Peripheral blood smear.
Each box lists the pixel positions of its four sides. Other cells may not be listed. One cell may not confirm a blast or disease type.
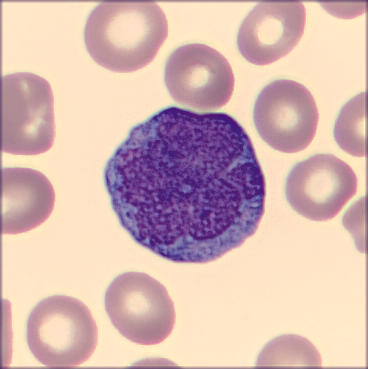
left=101, top=105, right=267, bottom=265: acute promyelocytic leukemia (AML-M3) cell